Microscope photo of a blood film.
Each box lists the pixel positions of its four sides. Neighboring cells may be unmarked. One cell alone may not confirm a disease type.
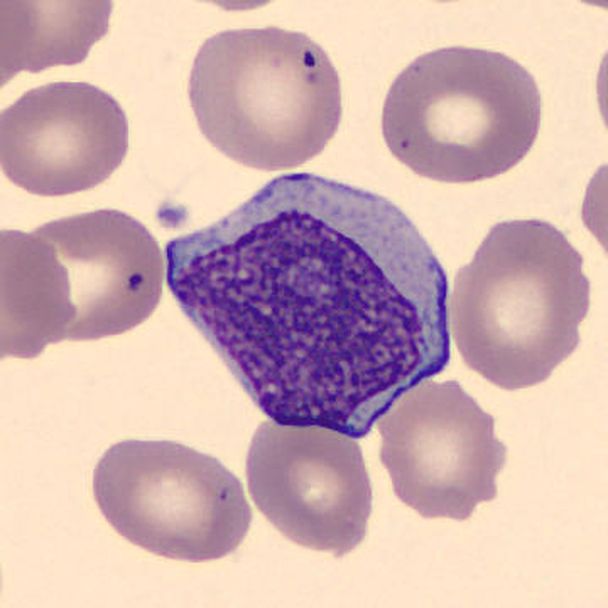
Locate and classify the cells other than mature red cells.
Myeloblast: left=163, top=171, right=453, bottom=440